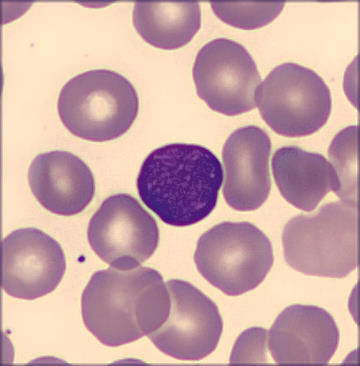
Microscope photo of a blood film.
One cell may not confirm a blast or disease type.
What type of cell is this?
Follicular lymphoma cell.